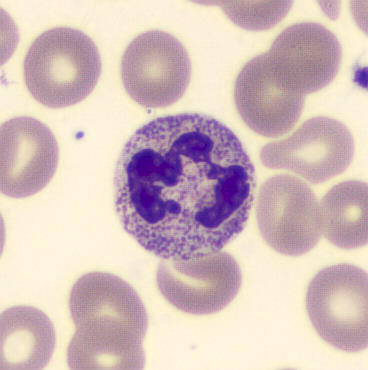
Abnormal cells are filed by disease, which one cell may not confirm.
Blood smear, cell morphology.
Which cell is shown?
Neutrophil.